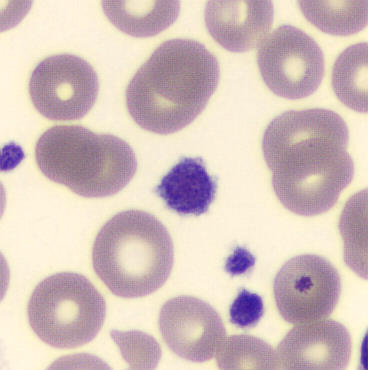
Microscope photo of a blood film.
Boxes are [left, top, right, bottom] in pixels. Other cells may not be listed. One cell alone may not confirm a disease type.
[154, 155, 218, 216]: giant platelet
[356, 316, 368, 370]: giant platelet